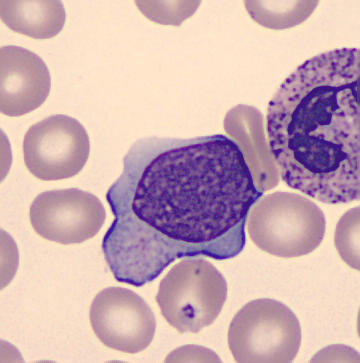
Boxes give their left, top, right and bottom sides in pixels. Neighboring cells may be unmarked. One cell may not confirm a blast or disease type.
Stained blood film.
left=101, top=132, right=257, bottom=285: hyperbasophilic/activated lymphocyte